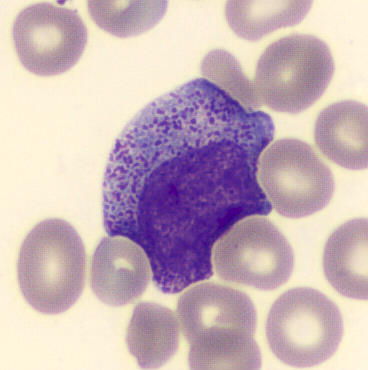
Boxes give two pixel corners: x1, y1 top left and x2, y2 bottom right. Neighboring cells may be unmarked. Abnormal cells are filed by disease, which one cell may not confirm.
Peripheral blood smear.
Promyelocyte: x1=98 y1=76 x2=277 y2=295